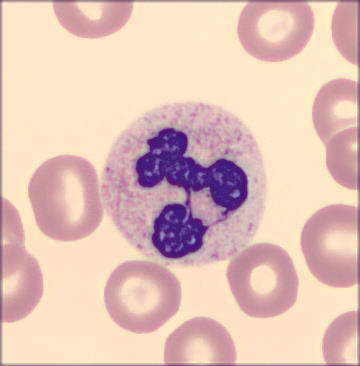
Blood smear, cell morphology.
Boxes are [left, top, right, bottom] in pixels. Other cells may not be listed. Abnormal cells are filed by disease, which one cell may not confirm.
Neutrophil: [99, 98, 269, 269]